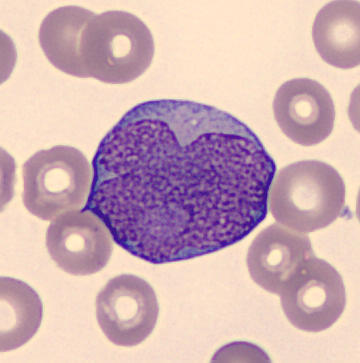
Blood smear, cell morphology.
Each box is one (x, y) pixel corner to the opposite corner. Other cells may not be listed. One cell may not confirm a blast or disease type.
Myeloblast: (83, 95) to (273, 267)